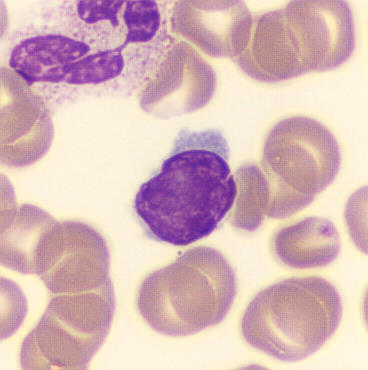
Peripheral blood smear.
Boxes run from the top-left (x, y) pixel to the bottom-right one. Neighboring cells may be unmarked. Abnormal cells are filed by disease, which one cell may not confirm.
(8, 2) to (173, 84): neutrophil
(128, 124) to (233, 247): lymphocyte